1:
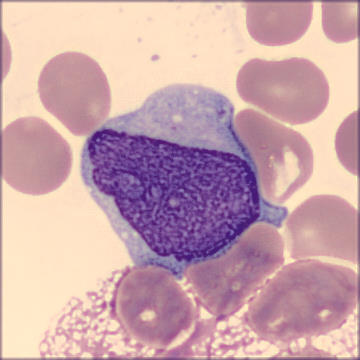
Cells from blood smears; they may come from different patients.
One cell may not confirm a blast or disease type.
Undifferentiated blast.
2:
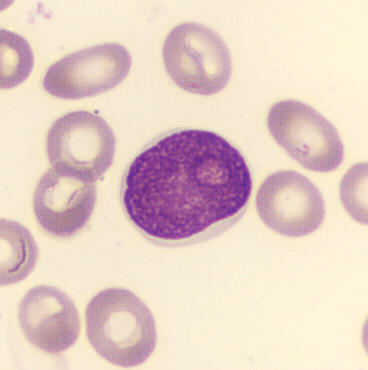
Lymphoblast.
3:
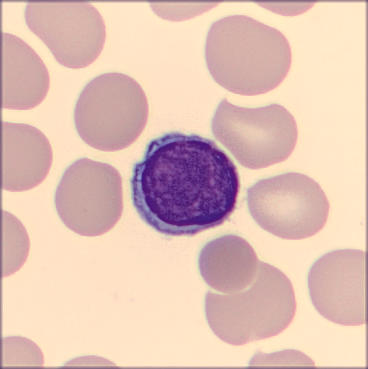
Chronic lymphocytic leukemia cell.
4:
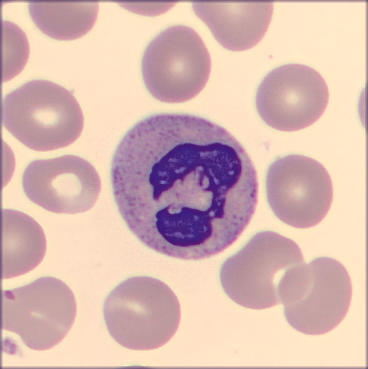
Neutrophil.
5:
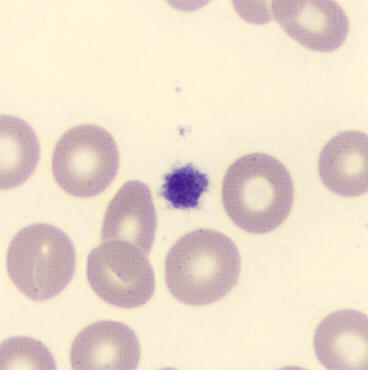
Giant platelet.
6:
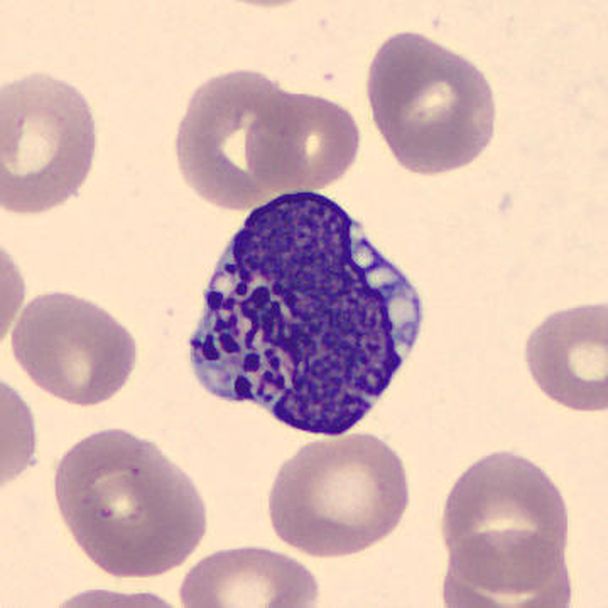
Large granular lymphocyte.